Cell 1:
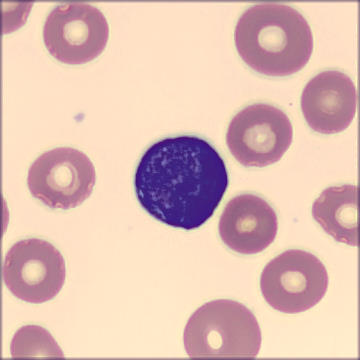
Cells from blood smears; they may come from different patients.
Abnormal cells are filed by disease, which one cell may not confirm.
Lymphoblast.
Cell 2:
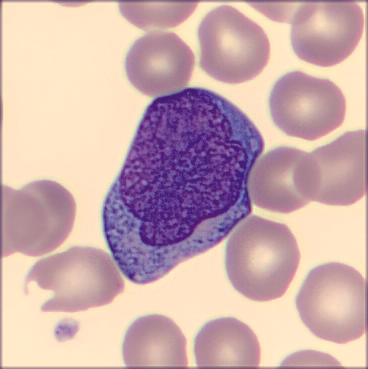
Myeloblast.
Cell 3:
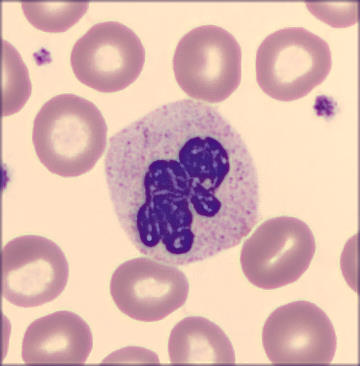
Neutrophil.
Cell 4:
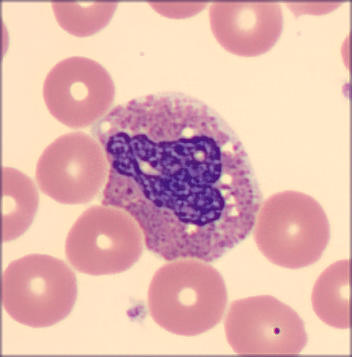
Eosinophil.
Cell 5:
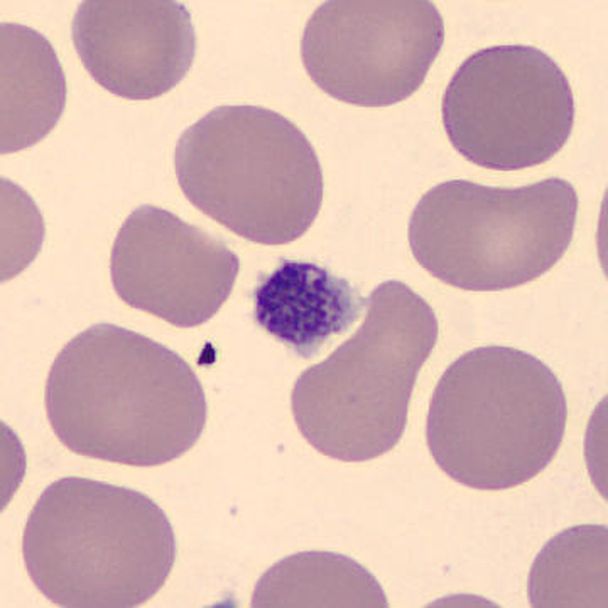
Giant platelet.
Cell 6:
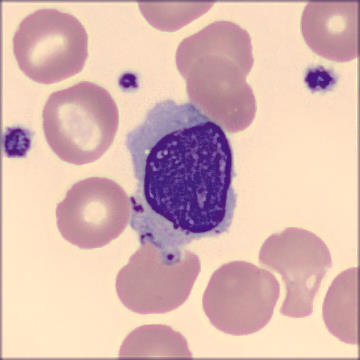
Large granular lymphocyte.
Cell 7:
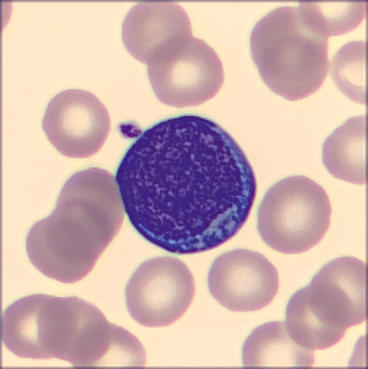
Lymphoblast.
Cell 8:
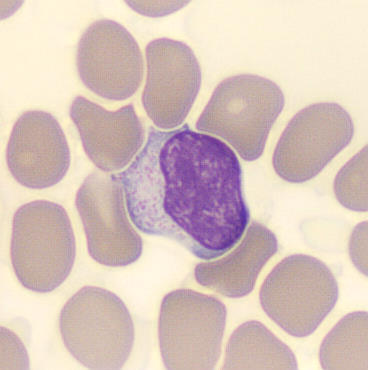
Large granular lymphocyte.